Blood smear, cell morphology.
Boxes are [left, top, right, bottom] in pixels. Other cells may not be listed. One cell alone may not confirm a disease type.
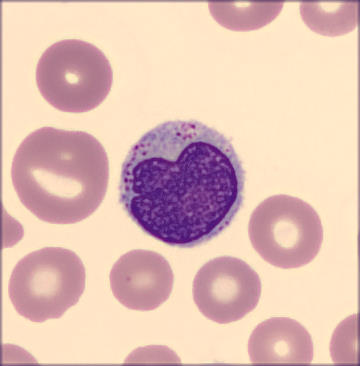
Large granular lymphocyte: [117, 118, 246, 248]